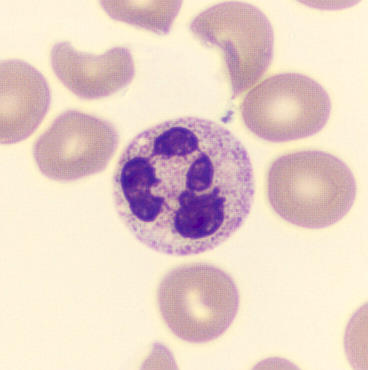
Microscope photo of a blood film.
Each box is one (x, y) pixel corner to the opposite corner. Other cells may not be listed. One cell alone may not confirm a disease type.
Neutrophil: (110, 115) to (256, 260)